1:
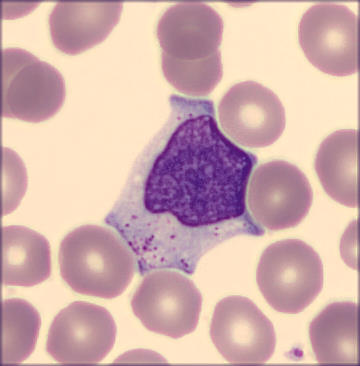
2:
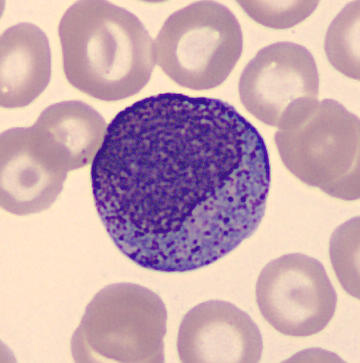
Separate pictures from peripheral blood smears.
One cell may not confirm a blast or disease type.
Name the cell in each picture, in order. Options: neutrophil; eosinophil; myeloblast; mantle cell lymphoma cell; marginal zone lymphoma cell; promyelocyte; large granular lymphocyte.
1: large granular lymphocyte
2: promyelocyte